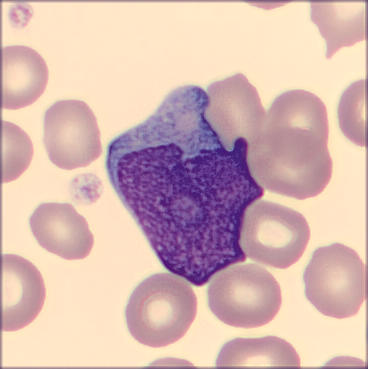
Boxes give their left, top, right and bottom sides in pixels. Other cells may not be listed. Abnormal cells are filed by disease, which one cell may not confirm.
Stained blood film.
left=102, top=84, right=260, bottom=290: lymphoblast